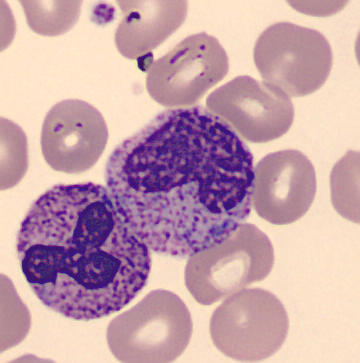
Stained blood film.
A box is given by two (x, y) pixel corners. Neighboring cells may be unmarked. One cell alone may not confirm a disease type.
Metamyelocyte: (104, 104)-(255, 256)